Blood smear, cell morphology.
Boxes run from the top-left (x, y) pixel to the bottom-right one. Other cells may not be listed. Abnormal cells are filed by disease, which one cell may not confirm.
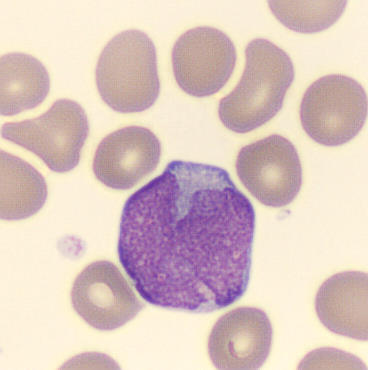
(114, 155) to (259, 316): undifferentiated blast